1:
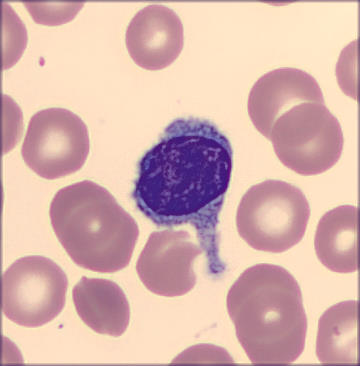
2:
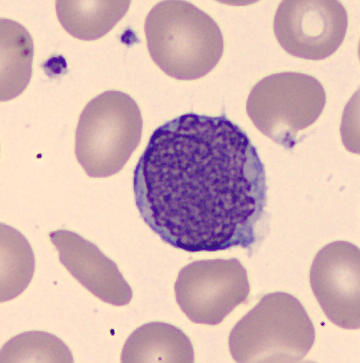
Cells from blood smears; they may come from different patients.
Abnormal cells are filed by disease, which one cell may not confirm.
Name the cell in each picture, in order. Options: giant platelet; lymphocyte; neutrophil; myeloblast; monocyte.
1: lymphocyte
2: monocyte